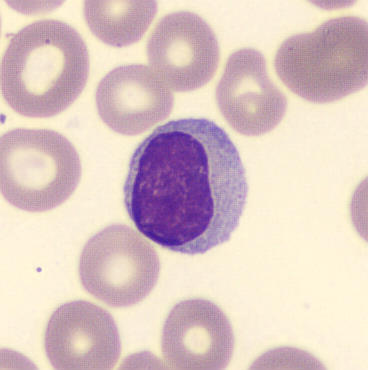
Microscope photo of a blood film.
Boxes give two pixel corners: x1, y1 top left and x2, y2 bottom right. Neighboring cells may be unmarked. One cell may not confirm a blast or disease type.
Lymphocyte: x1=122 y1=116 x2=251 y2=258